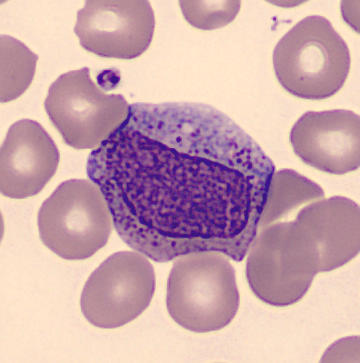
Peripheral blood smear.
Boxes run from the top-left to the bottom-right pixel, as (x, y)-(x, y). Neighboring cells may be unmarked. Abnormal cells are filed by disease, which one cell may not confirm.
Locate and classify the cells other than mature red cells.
Promyelocyte: (83, 98)-(276, 268)